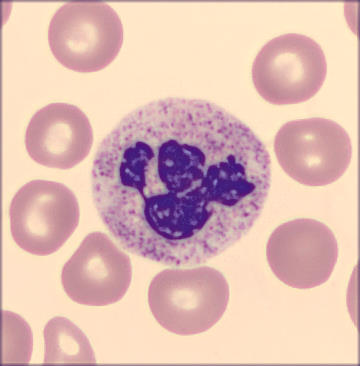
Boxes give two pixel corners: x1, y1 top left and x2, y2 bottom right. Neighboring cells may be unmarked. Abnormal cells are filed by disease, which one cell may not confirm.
Stained blood film.
Neutrophil: x1=89 y1=93 x2=271 y2=269